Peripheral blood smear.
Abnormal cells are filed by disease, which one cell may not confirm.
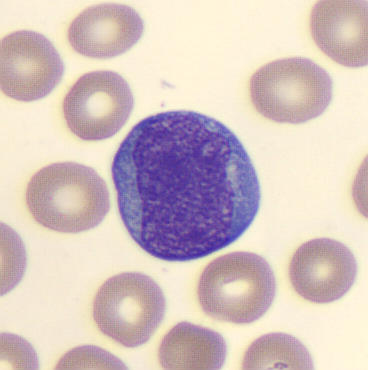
The cell is a myeloblast.